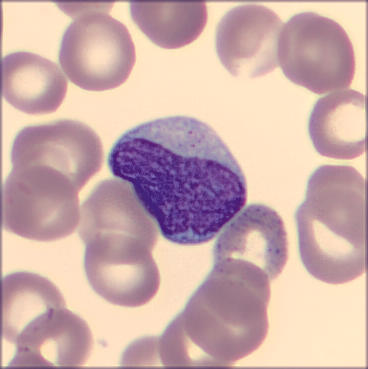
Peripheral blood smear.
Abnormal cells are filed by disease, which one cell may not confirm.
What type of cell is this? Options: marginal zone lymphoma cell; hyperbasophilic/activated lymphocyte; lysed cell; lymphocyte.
Lymphocyte.